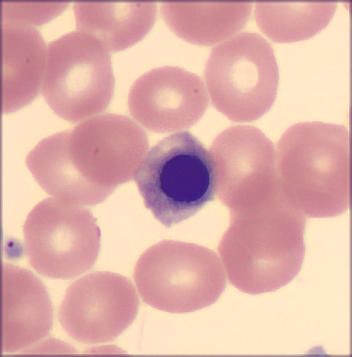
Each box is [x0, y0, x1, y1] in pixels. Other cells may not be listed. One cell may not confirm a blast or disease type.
Stained blood film.
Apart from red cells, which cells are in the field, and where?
Erythroblast: [136, 131, 219, 226]